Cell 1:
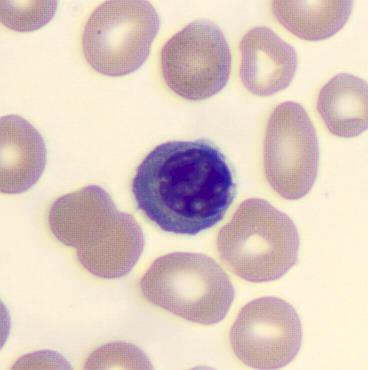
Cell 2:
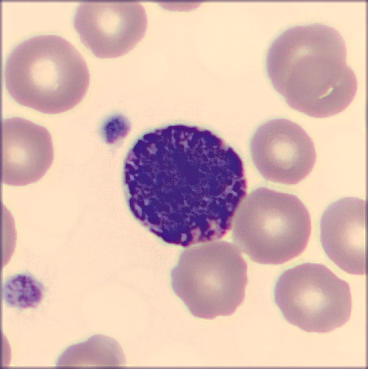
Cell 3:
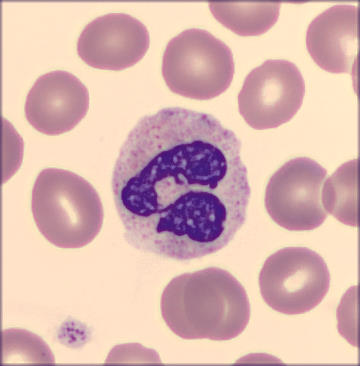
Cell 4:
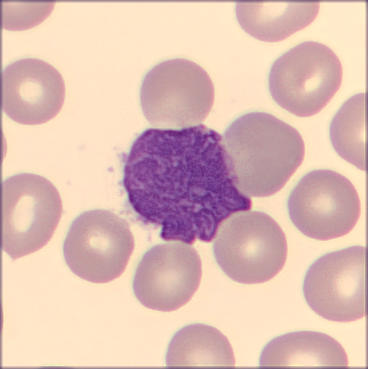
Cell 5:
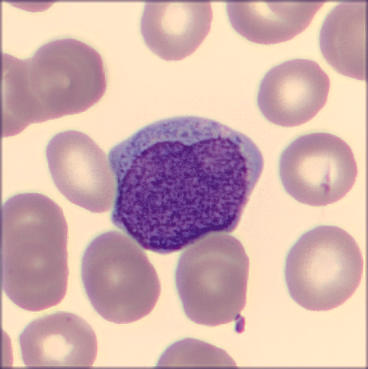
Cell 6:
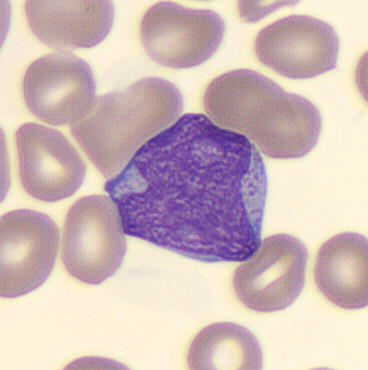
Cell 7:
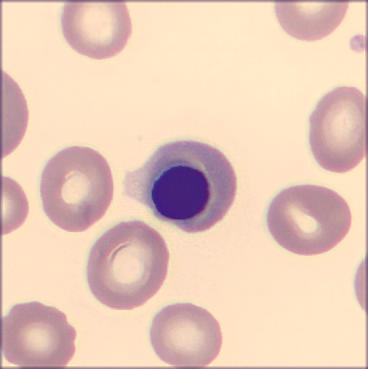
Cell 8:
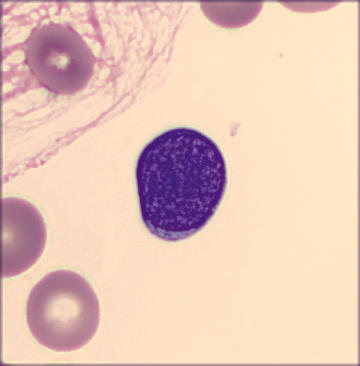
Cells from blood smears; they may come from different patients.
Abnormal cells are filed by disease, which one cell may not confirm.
Cell 1: erythroblast
Cell 2: basophil
Cell 3: neutrophil
Cell 4: lysed cell
Cell 5: myeloblast
Cell 6: myeloblast
Cell 7: erythroblast
Cell 8: lymphoblast